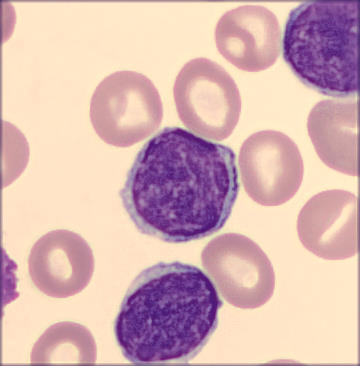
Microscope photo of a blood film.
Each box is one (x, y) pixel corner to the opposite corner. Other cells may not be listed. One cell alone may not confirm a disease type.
3 cells are marked: chronic lymphocytic leukemia cell (3).
Chronic lymphocytic leukemia cell: (111, 259) to (222, 364)
Chronic lymphocytic leukemia cell: (121, 126) to (239, 245)
Chronic lymphocytic leukemia cell: (278, 0) to (360, 102)